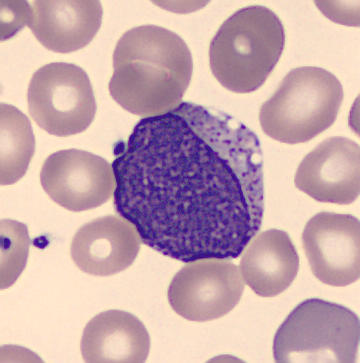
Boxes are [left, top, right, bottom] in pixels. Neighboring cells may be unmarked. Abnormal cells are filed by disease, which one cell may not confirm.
Peripheral blood smear.
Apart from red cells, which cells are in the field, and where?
Large granular lymphocyte: [110, 99, 264, 264]